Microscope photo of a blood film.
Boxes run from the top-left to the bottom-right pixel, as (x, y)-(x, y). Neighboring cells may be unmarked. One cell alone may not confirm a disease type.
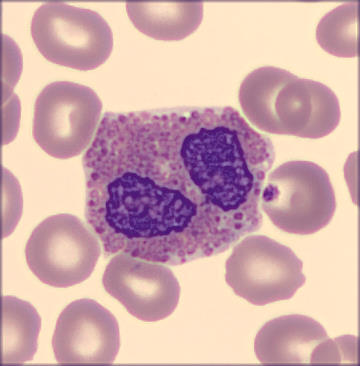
Eosinophil: (81, 101)-(270, 268)